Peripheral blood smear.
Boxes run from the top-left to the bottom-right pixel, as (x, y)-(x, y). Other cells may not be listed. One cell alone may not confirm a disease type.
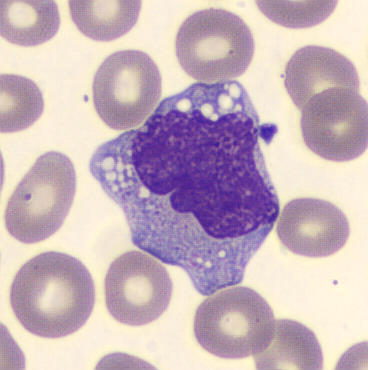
(88, 74)-(284, 298): monocyte